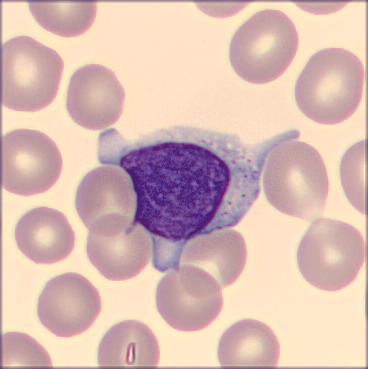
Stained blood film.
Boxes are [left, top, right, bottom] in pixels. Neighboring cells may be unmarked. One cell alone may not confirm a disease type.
[120, 121, 258, 271]: large granular lymphocyte